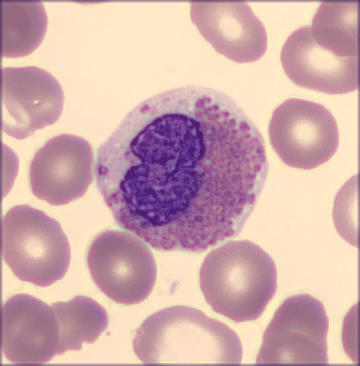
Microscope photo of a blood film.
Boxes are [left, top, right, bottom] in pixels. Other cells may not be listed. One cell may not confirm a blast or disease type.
Eosinophil: [93, 83, 269, 254]